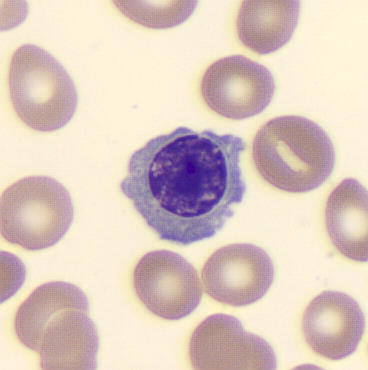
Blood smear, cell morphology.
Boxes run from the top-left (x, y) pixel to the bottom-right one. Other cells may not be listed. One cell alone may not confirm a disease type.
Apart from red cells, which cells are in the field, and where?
Erythroblast: (121, 125) to (247, 246)